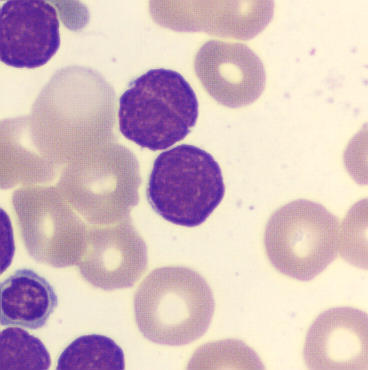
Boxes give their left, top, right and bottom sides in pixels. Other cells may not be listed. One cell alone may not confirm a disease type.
Peripheral blood smear.
5 cells are marked: follicular lymphoma cell (4) and erythroblast (1).
left=0, top=0, right=66, bottom=69: follicular lymphoma cell
left=0, top=267, right=42, bottom=320: erythroblast
left=57, top=323, right=130, bottom=370: follicular lymphoma cell
left=116, top=64, right=199, bottom=149: follicular lymphoma cell
left=146, top=143, right=225, bottom=227: follicular lymphoma cell